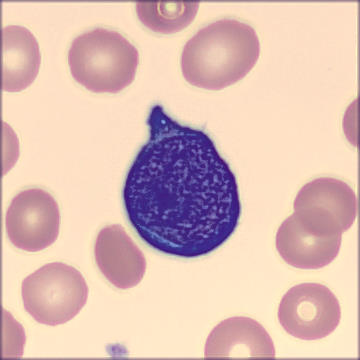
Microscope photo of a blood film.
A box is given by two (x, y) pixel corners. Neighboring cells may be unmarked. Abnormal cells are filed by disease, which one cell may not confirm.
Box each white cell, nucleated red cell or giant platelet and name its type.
Lymphoblast: (121, 108)-(243, 261)